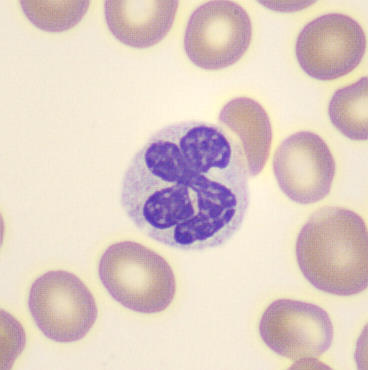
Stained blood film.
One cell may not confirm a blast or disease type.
The cell is a neutrophil.